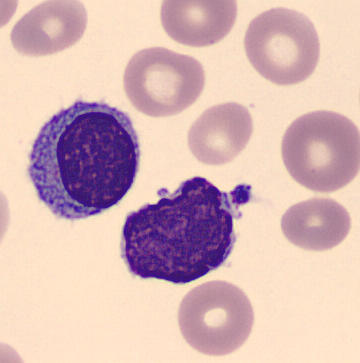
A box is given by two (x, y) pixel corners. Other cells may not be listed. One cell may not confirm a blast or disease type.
Microscope photo of a blood film.
Lymphocyte: (25, 97)-(141, 220)
Lymphocyte: (120, 174)-(237, 285)